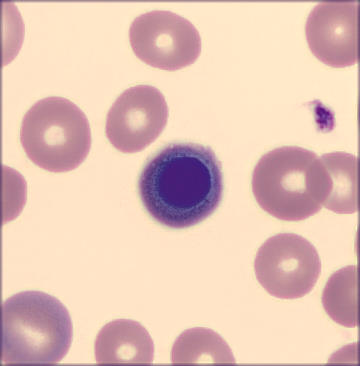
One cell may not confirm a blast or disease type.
Microscope photo of a blood film.
Erythroblast.